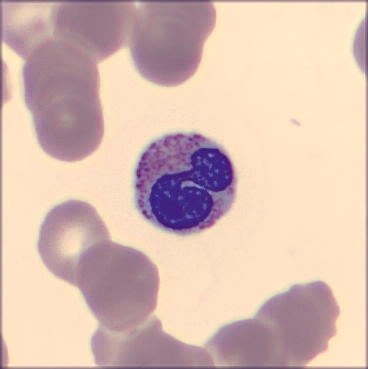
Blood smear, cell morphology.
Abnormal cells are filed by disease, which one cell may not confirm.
Classified as an eosinophil.